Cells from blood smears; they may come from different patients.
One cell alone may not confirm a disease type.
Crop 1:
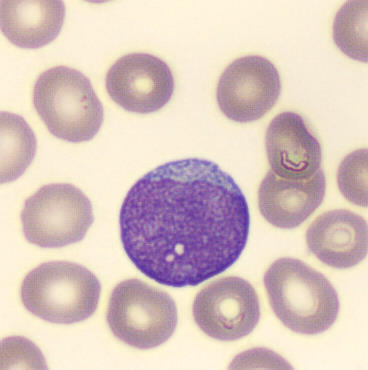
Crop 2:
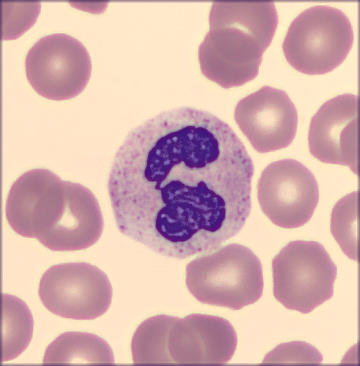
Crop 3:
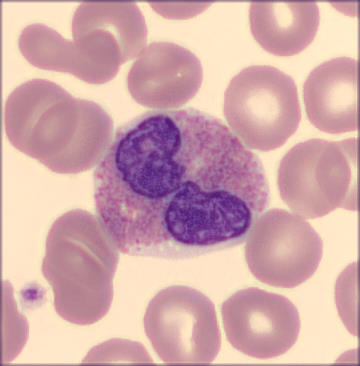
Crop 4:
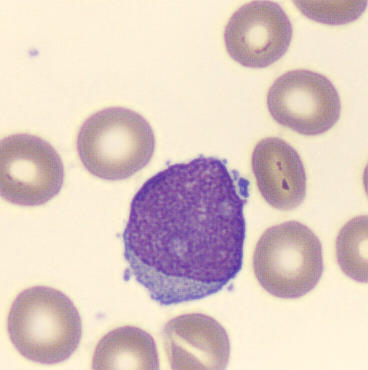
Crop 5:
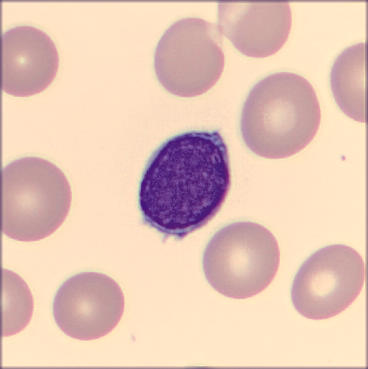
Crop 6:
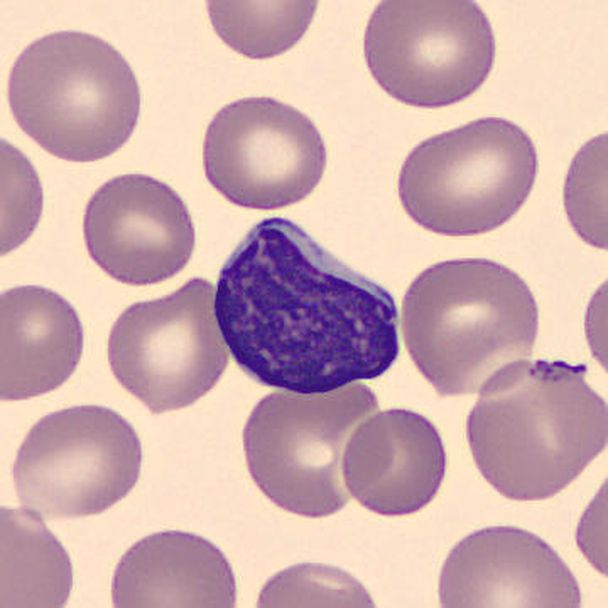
Crop 1: undifferentiated blast
Crop 2: neutrophil
Crop 3: eosinophil
Crop 4: undifferentiated blast
Crop 5: lymphoblast
Crop 6: chronic lymphocytic leukemia cell